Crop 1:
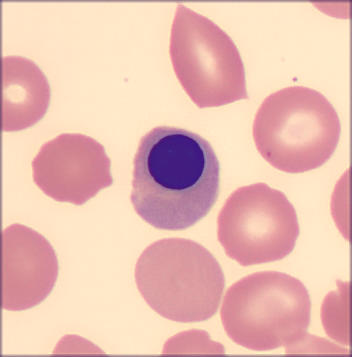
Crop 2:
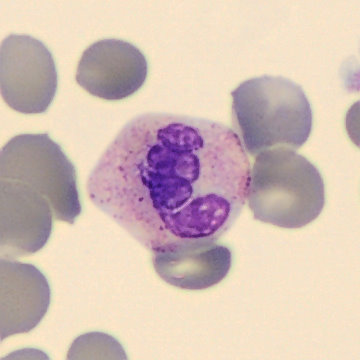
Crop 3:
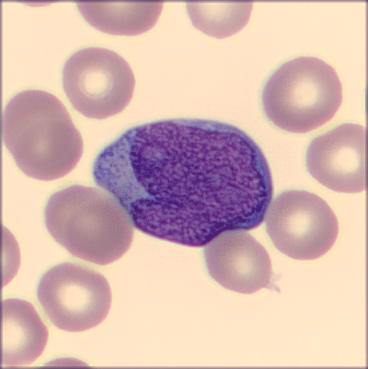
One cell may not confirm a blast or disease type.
Stained blood films; one typed cell per picture, not always from one patient.
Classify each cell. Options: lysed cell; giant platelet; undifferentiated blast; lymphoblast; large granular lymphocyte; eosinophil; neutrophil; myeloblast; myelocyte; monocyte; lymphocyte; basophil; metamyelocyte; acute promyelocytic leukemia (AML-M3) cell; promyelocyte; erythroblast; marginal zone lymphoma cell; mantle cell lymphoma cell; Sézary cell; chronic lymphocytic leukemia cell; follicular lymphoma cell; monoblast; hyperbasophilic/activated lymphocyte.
Crop 1: erythroblast
Crop 2: neutrophil
Crop 3: myeloblast